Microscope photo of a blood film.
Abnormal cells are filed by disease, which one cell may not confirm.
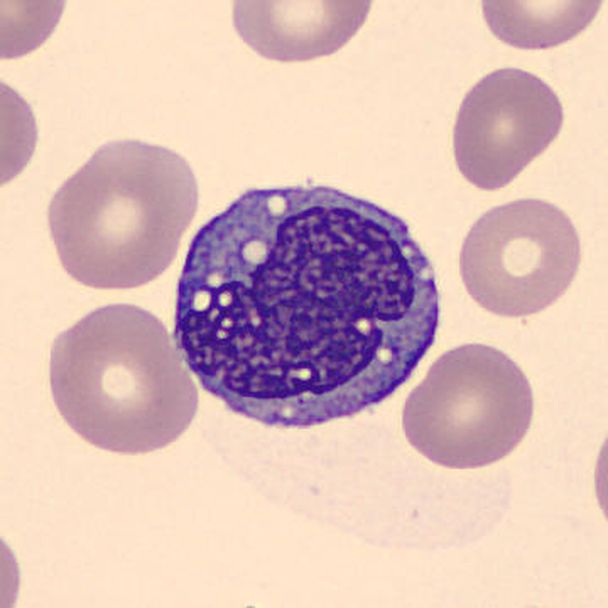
Cell type: monocyte.